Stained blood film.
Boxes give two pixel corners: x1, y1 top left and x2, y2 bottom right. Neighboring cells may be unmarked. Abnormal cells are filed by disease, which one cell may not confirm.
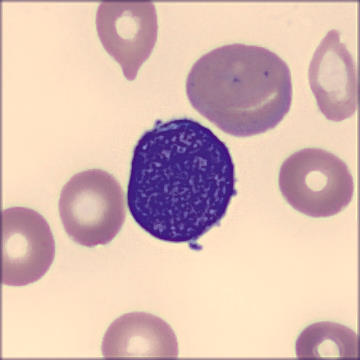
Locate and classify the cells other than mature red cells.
Undifferentiated blast: x1=126 y1=115 x2=237 y2=244